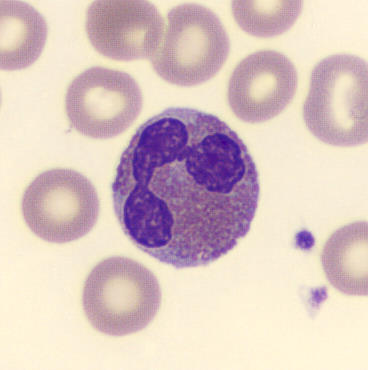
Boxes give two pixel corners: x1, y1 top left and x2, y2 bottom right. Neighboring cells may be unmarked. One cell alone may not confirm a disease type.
Stained blood film.
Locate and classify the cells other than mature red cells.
Eosinophil: x1=109 y1=106 x2=262 y2=269